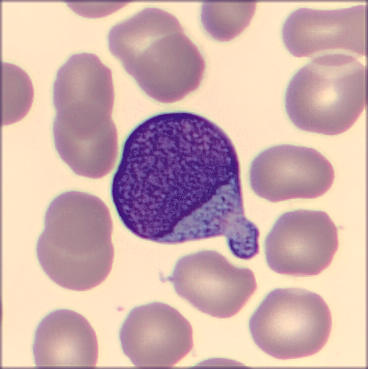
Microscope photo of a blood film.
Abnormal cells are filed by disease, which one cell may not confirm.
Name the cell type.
Myeloblast.